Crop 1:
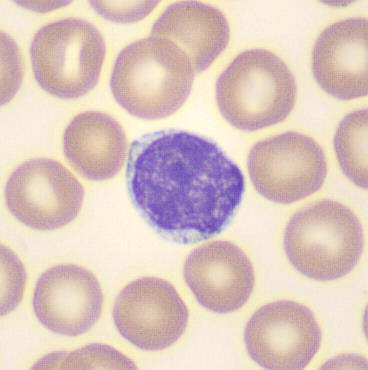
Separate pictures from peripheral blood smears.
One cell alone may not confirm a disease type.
Chronic lymphocytic leukemia cell.
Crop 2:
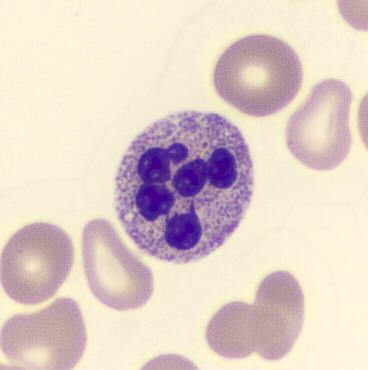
Neutrophil.
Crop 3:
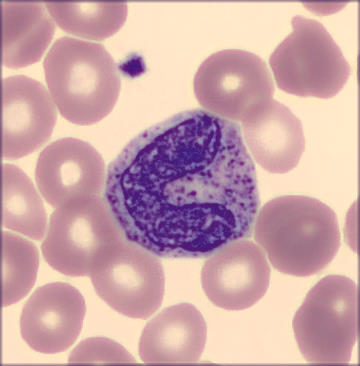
Neutrophil.